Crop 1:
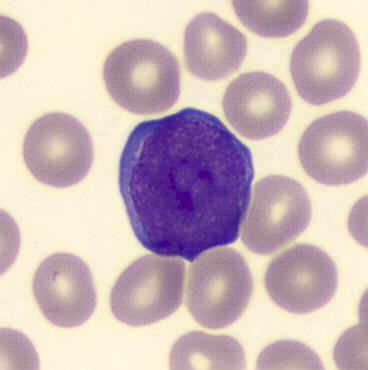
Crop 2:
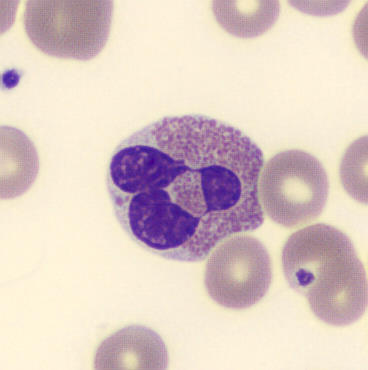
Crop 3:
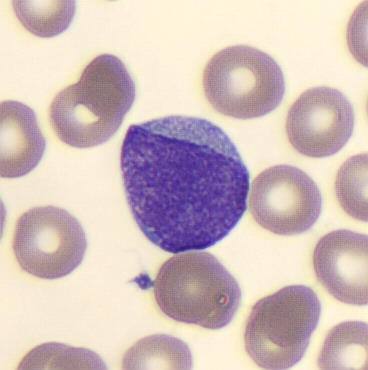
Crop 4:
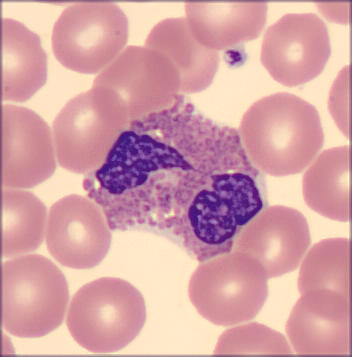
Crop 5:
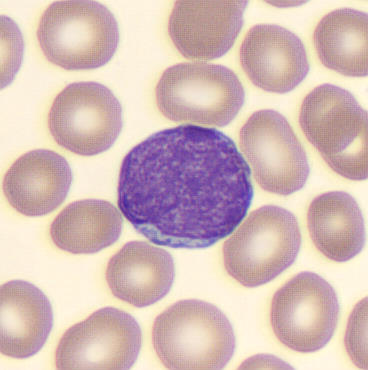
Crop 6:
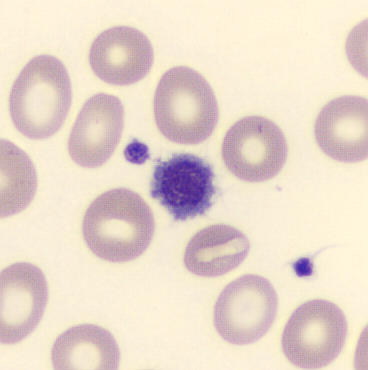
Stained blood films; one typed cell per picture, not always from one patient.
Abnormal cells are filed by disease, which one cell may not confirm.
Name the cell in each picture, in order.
Crop 1: myeloblast
Crop 2: eosinophil
Crop 3: myeloblast
Crop 4: eosinophil
Crop 5: mantle cell lymphoma cell
Crop 6: giant platelet